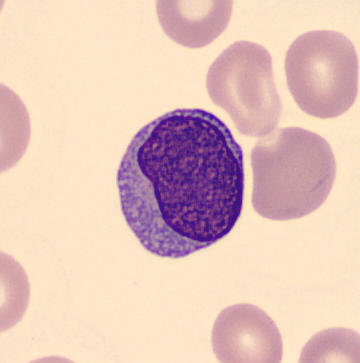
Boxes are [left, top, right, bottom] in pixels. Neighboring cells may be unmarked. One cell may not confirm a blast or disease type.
Microscope photo of a blood film.
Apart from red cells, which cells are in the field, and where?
Marginal zone lymphoma cell: [114, 106, 248, 259]